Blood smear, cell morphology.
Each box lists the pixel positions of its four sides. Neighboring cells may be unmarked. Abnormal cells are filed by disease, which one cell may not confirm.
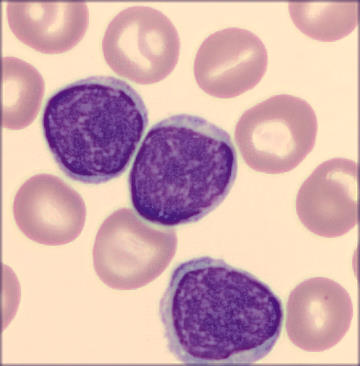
3 cells are marked: chronic lymphocytic leukemia cell (3).
Chronic lymphocytic leukemia cell: left=40, top=75, right=146, bottom=183
Chronic lymphocytic leukemia cell: left=127, top=112, right=237, bottom=227
Chronic lymphocytic leukemia cell: left=159, top=252, right=282, bottom=363